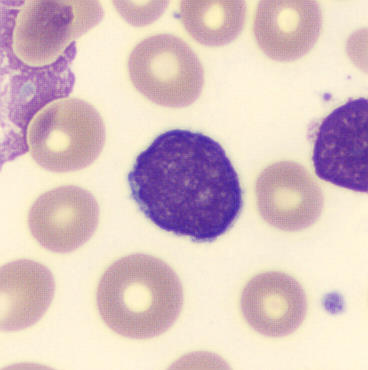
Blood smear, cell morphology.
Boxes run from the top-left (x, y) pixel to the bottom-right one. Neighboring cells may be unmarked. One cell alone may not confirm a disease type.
(126, 125) to (244, 243): mantle cell lymphoma cell